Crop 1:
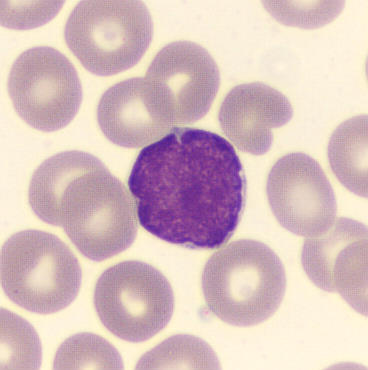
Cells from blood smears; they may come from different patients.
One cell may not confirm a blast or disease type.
Mantle cell lymphoma cell.
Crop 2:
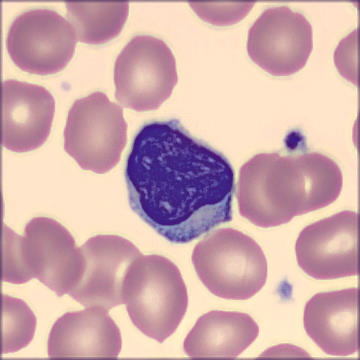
Chronic lymphocytic leukemia cell.
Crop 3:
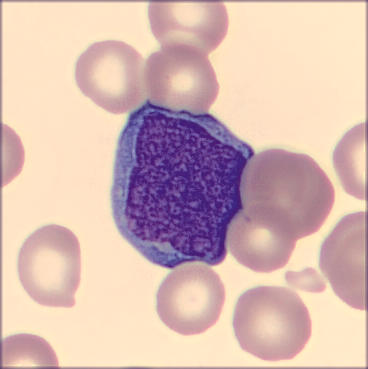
Myeloblast.
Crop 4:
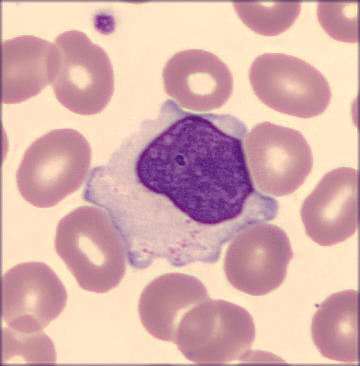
Large granular lymphocyte.